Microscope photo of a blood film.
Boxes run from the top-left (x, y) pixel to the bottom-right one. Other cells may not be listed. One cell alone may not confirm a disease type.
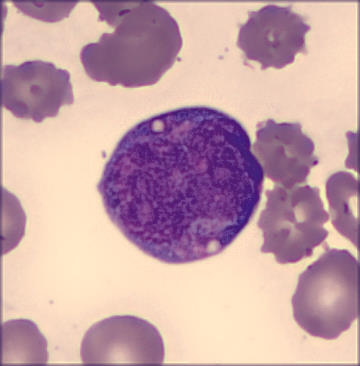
(95, 104) to (263, 265): acute promyelocytic leukemia (AML-M3) cell